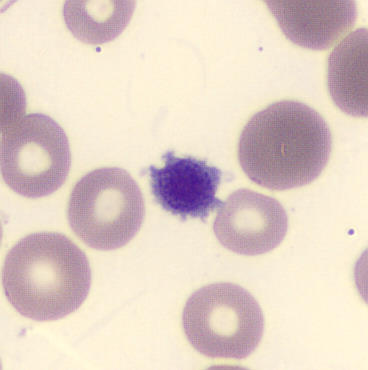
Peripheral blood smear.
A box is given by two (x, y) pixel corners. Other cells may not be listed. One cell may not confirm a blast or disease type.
(146, 152)-(224, 221): giant platelet